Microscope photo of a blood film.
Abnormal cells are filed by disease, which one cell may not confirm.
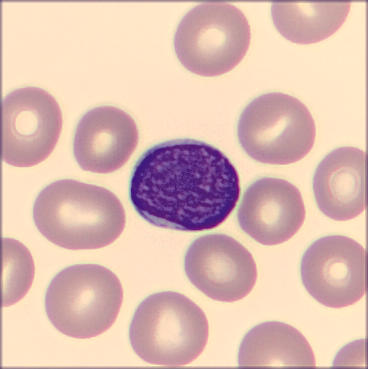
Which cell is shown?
This is a lymphoblast.